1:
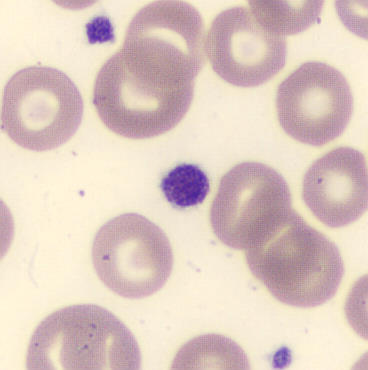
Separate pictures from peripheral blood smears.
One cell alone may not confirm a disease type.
Giant platelet.
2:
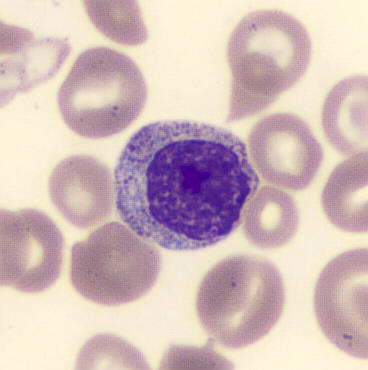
Myelocyte.